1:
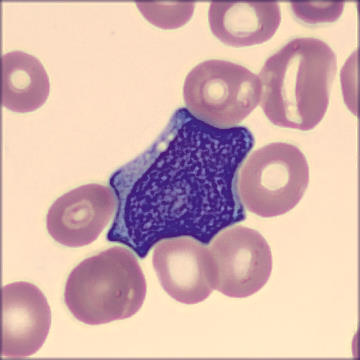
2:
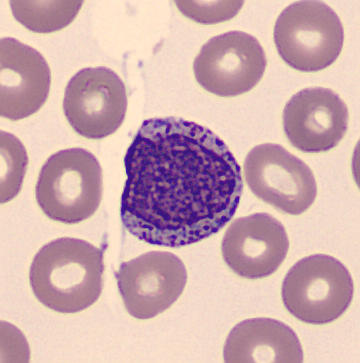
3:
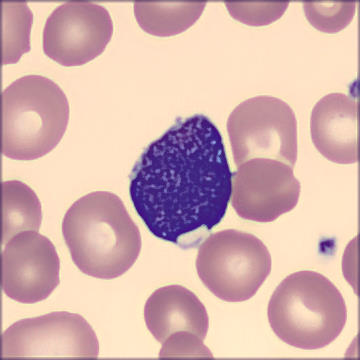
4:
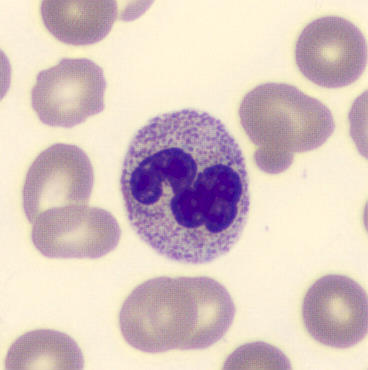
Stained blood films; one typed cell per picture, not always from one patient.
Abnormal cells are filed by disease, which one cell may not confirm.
1: undifferentiated blast
2: metamyelocyte
3: lymphoblast
4: neutrophil